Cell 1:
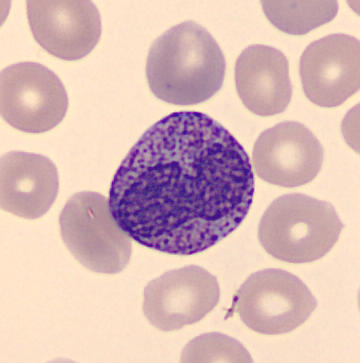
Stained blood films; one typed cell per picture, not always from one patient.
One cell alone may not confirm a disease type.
Metamyelocyte.
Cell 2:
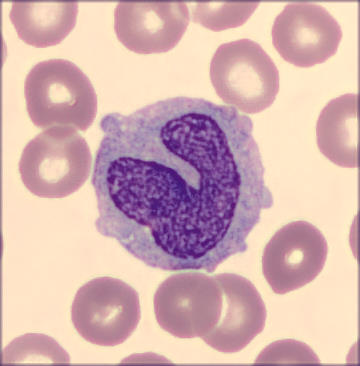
Monocyte.